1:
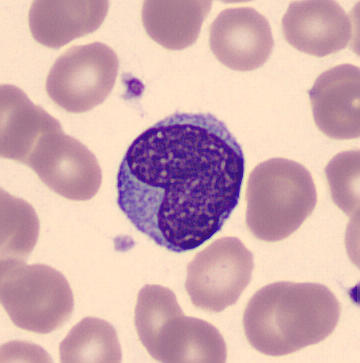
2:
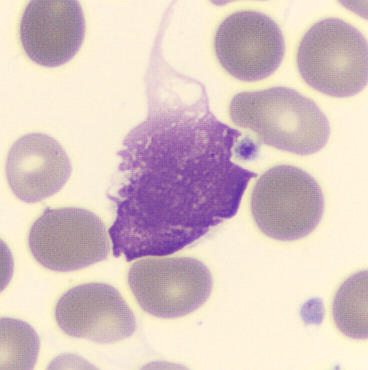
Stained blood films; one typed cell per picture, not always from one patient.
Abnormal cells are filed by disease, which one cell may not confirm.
1: hyperbasophilic/activated lymphocyte
2: lysed cell